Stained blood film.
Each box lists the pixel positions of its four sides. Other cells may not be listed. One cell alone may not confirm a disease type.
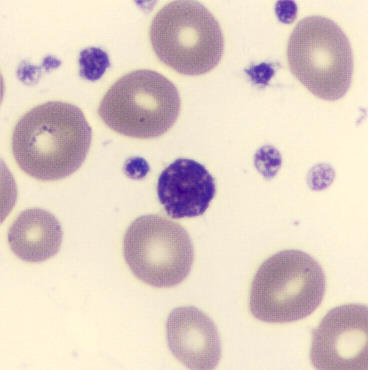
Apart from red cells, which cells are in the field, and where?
Giant platelet: left=154, top=157, right=217, bottom=218